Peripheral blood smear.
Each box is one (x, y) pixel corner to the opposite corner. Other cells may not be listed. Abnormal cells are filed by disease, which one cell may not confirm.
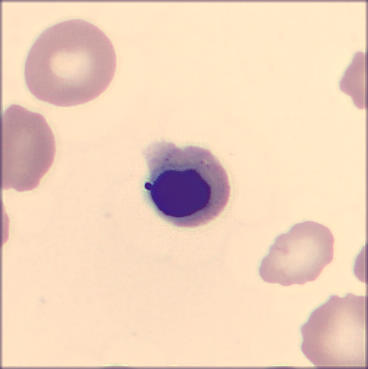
(140, 143) to (231, 229): erythroblast